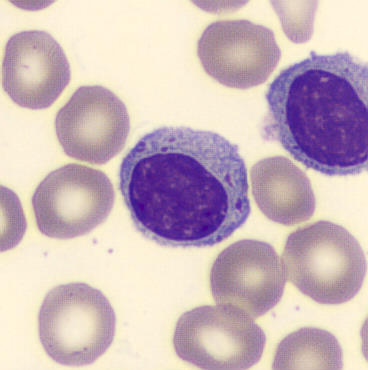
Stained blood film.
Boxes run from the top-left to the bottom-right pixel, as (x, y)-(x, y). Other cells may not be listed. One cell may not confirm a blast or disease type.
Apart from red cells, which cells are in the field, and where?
Large granular lymphocyte: (118, 122)-(254, 252)
Lymphocyte: (261, 48)-(368, 177)